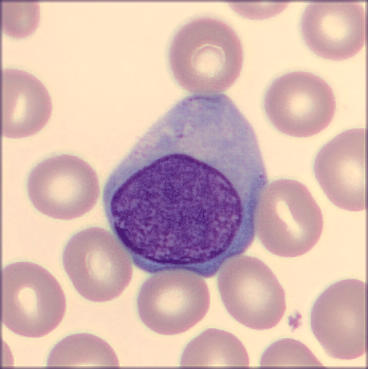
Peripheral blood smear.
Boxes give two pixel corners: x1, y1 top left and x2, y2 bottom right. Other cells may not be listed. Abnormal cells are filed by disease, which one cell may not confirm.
Hyperbasophilic/activated lymphocyte: x1=101 y1=91 x2=268 y2=280